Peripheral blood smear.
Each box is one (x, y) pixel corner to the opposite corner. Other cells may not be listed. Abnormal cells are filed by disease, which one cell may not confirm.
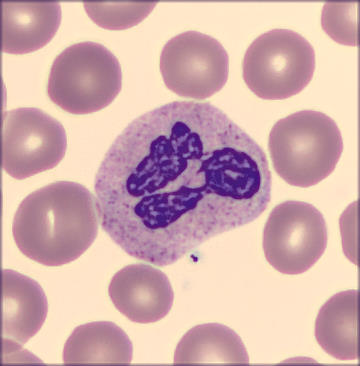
Neutrophil: (91, 98) to (273, 268)